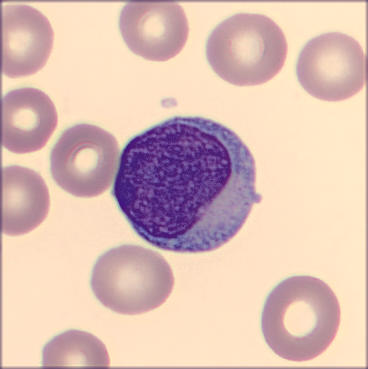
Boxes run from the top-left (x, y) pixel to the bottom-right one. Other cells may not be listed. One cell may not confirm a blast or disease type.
Blood smear, cell morphology.
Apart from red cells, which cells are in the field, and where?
Myeloblast: (110, 114) to (259, 257)